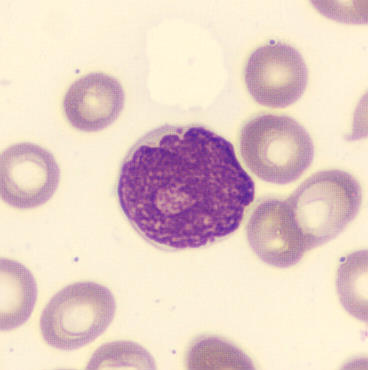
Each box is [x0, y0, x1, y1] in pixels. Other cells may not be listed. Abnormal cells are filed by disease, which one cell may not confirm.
Blood smear, cell morphology.
Lymphoblast: [114, 120, 255, 253]